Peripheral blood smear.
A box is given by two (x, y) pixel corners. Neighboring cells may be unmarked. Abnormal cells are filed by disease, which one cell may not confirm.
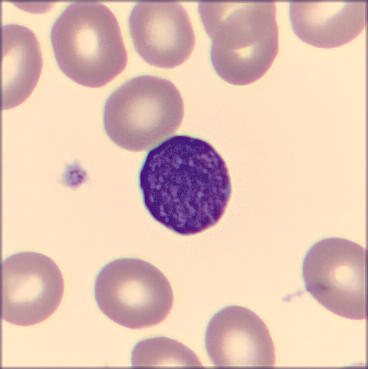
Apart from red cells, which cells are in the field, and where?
Lymphoblast: (136, 133)-(231, 235)